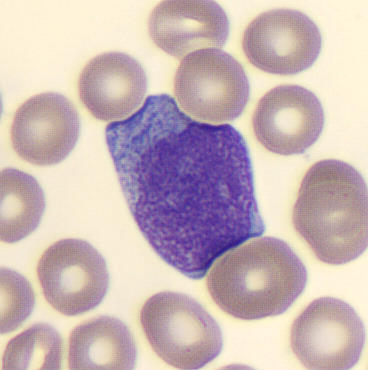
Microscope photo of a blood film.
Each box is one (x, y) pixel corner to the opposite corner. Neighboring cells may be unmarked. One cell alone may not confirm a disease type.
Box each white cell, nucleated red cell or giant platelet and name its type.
Myeloblast: (100, 90) to (268, 280)